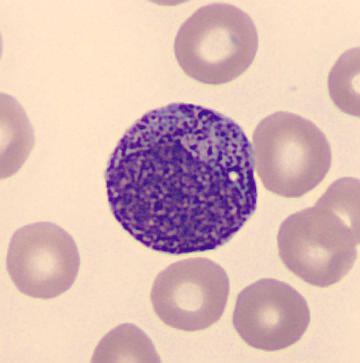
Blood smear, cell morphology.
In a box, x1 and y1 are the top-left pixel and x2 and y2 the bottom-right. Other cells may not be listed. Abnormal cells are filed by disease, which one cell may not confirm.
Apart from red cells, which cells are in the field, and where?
Promyelocyte: x1=103 y1=99 x2=258 y2=255